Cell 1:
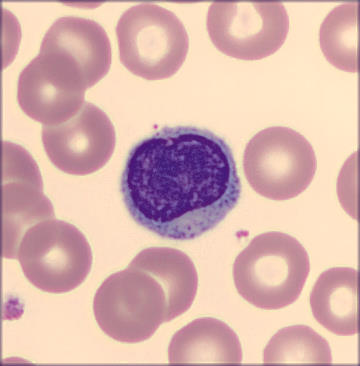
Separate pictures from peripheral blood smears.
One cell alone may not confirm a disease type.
Lymphocyte.
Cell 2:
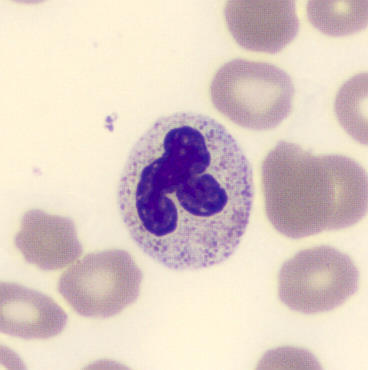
Neutrophil.
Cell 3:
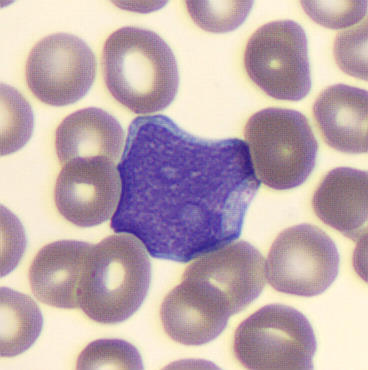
Myeloblast.
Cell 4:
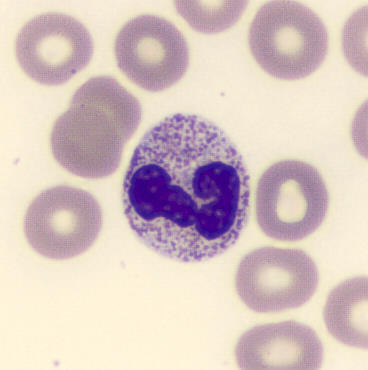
Neutrophil.
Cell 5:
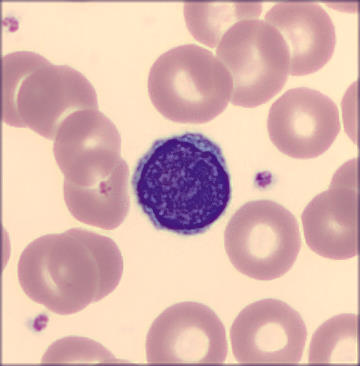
Lymphocyte.
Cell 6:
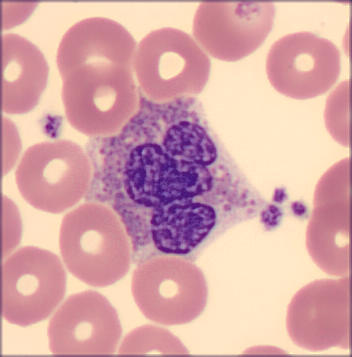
Eosinophil.